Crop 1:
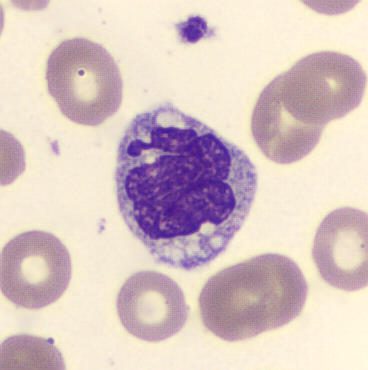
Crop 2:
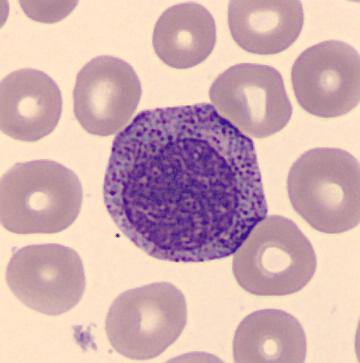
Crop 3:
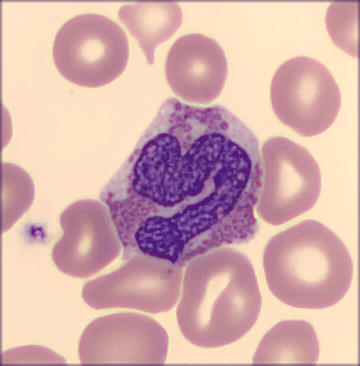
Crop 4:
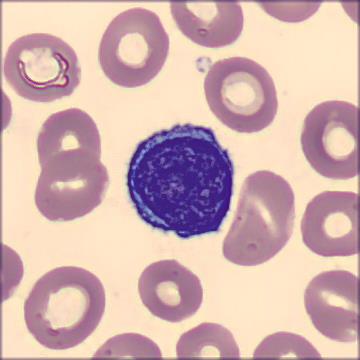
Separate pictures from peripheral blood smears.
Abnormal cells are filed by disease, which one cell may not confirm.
Crop 1: monocyte
Crop 2: promyelocyte
Crop 3: eosinophil
Crop 4: lymphocyte